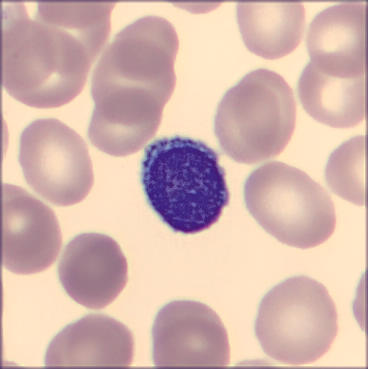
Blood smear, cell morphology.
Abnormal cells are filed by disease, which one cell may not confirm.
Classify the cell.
Lymphocyte.